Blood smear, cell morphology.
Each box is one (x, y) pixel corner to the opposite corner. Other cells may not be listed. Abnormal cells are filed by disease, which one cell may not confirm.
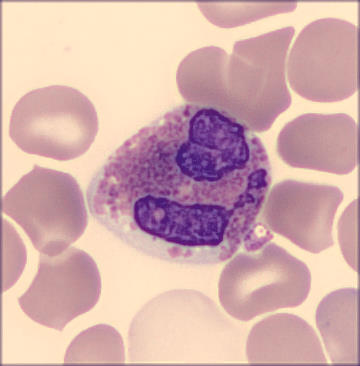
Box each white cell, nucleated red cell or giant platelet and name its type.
Eosinophil: (87, 102) to (271, 269)